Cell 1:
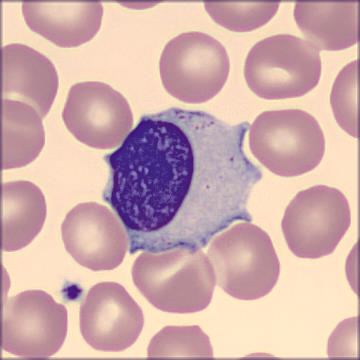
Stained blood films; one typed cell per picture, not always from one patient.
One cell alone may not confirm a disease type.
Large granular lymphocyte.
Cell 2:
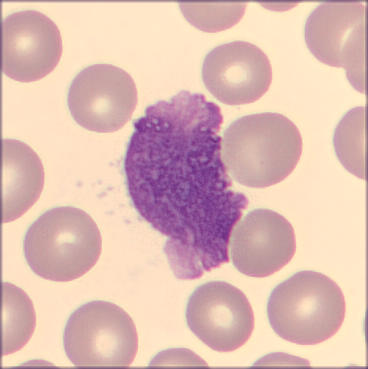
Lysed cell.
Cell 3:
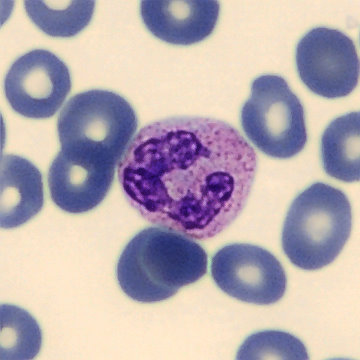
Neutrophil.
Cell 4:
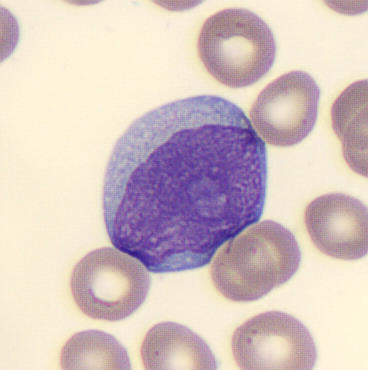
Myeloblast.